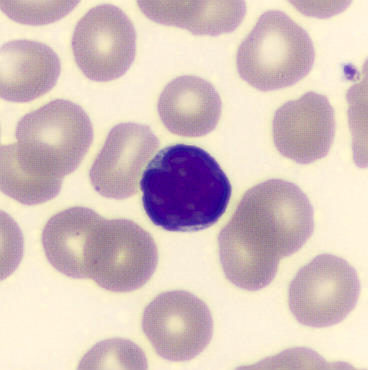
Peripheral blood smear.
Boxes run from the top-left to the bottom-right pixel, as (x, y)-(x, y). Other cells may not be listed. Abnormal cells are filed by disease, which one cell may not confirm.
(138, 140)-(234, 233): chronic lymphocytic leukemia cell